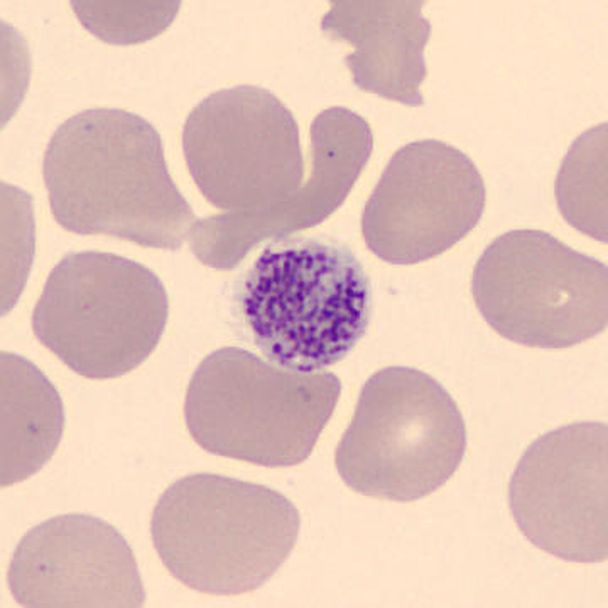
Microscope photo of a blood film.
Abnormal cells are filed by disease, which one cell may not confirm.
Giant platelet.